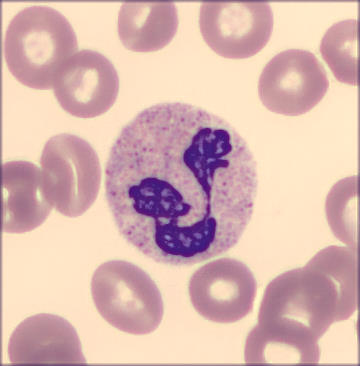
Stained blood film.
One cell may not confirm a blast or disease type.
Cell type: neutrophil.